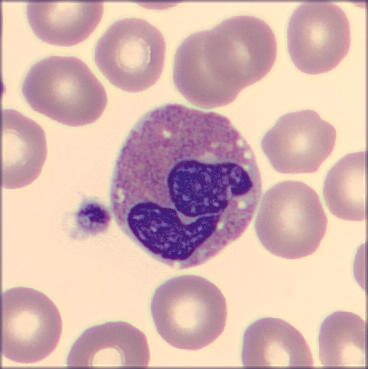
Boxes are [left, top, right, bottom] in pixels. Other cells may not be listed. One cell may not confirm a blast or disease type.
Peripheral blood smear.
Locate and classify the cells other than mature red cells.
Eosinophil: [109, 103, 262, 270]